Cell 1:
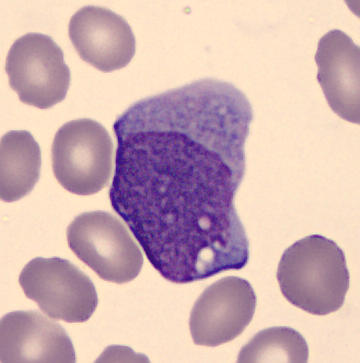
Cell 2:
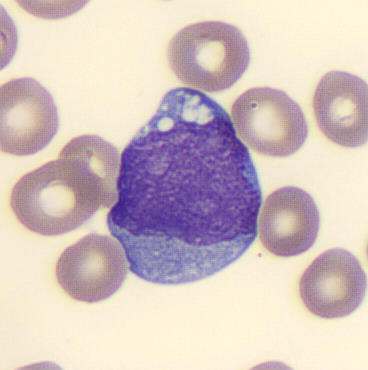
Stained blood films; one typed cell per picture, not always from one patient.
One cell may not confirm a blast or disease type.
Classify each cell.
Cell 1: myeloblast
Cell 2: myeloblast